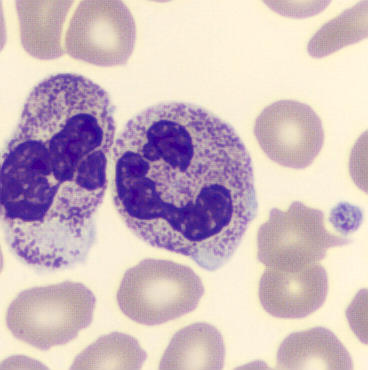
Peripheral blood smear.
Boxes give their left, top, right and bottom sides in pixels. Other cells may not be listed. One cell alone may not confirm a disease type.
Neutrophil: left=0, top=70, right=118, bottom=274
Neutrophil: left=111, top=100, right=260, bottom=273